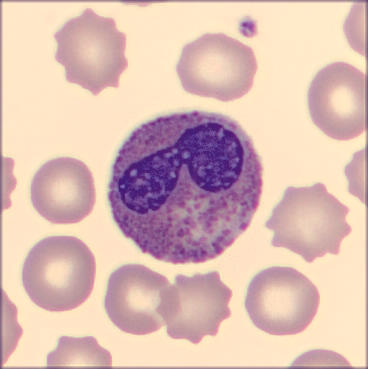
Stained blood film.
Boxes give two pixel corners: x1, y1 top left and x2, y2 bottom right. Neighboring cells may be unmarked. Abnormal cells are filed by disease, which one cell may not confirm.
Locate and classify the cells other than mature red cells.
Eosinophil: x1=105 y1=107 x2=264 y2=266